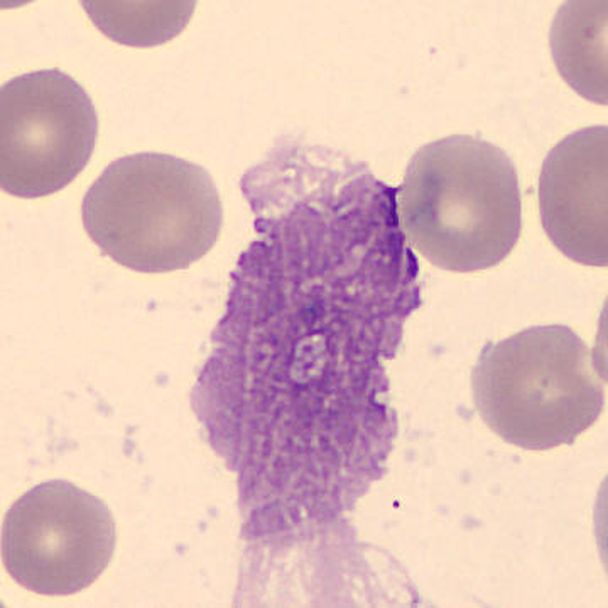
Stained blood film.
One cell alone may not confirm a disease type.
Lysed cell.